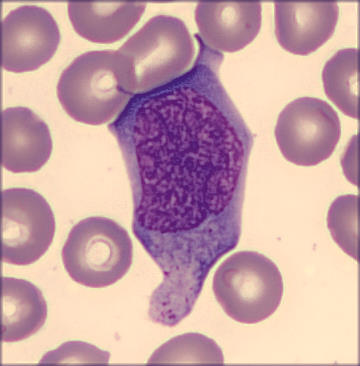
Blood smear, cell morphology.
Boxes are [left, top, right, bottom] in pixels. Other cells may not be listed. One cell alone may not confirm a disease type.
[113, 47, 251, 329]: hyperbasophilic/activated lymphocyte